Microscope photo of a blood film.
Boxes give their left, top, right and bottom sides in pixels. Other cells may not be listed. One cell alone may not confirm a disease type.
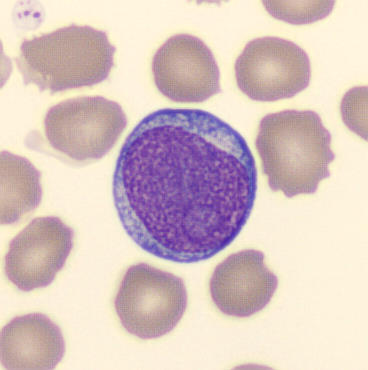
left=110, top=103, right=259, bottom=265: monoblast